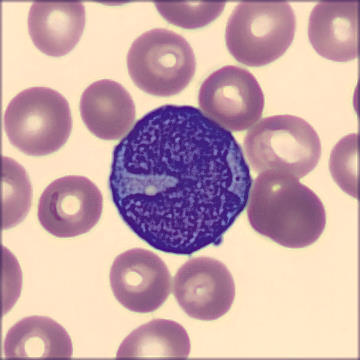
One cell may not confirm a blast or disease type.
Blood smear, cell morphology.
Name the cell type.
This is an acute promyelocytic leukemia (AML-M3) cell.